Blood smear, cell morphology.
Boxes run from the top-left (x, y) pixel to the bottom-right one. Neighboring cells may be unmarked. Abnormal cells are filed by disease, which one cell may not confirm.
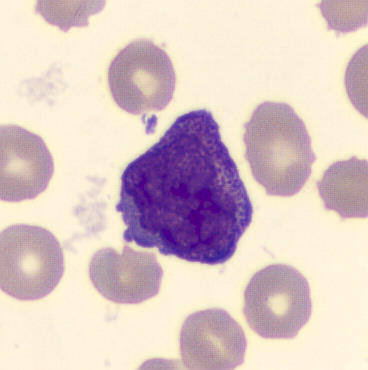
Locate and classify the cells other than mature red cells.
Acute promyelocytic leukemia (AML-M3) cell: (115, 108) to (256, 267)